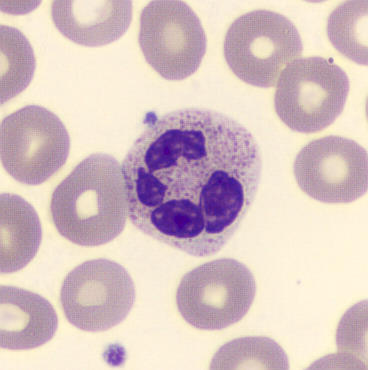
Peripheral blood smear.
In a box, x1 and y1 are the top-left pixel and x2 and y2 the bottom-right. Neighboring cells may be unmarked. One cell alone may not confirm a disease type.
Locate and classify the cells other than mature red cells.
Neutrophil: x1=120 y1=104 x2=263 y2=259